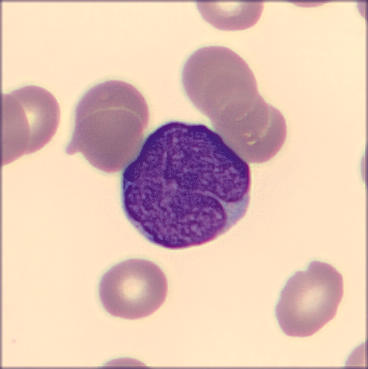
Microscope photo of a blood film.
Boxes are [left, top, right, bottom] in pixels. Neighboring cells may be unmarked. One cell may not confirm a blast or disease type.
Lymphoblast: [119, 119, 254, 252]